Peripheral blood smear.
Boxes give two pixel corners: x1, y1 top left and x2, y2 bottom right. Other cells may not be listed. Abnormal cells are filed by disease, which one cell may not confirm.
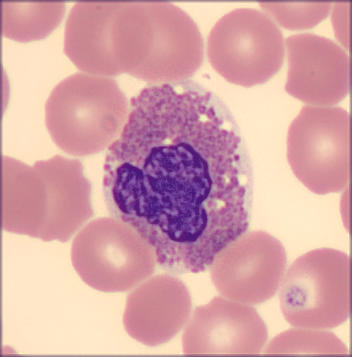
x1=102 y1=76 x2=254 y2=275: eosinophil